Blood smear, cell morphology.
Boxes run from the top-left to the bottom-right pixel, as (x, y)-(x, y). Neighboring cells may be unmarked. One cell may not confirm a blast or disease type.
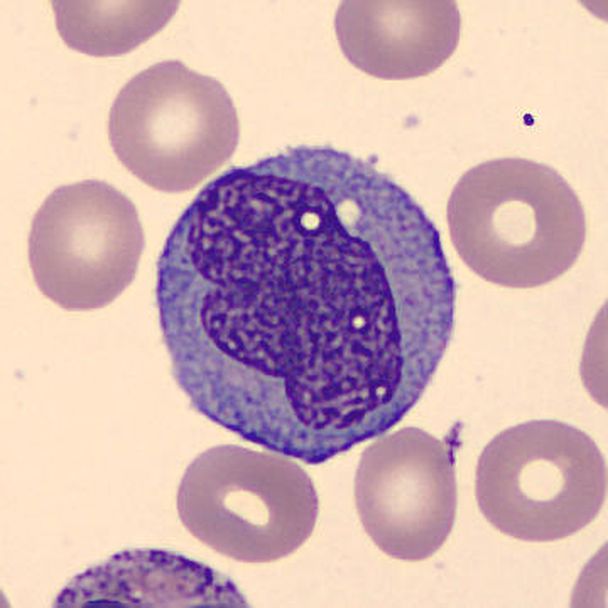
(153, 139)-(459, 466): monoblast